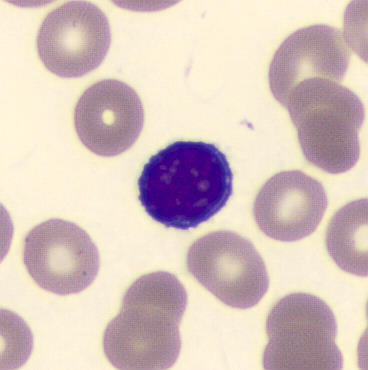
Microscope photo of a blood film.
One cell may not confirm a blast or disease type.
This is a lymphocyte.